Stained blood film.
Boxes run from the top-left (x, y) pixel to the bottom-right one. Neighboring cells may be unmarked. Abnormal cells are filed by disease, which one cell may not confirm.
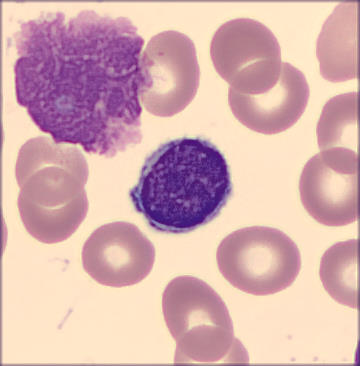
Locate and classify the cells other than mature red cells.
Lysed cell: (7, 13) to (142, 153)
Chronic lymphocytic leukemia cell: (129, 134) to (234, 236)